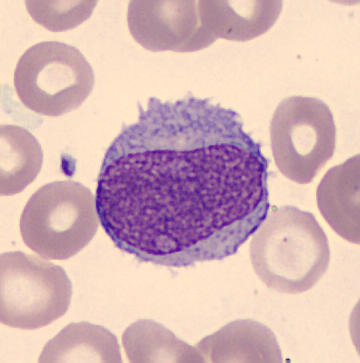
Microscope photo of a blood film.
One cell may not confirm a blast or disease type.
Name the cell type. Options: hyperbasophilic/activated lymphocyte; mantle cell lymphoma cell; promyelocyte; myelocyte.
Mantle cell lymphoma cell.